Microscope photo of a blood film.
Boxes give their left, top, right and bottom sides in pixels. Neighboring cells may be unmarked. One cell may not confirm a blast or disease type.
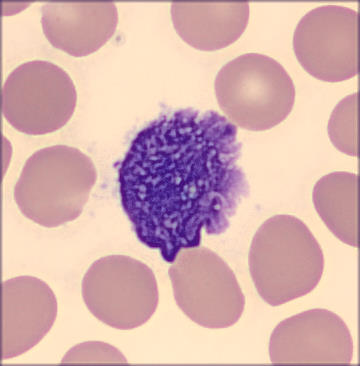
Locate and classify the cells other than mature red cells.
Lysed cell: left=112, top=105, right=249, bottom=263